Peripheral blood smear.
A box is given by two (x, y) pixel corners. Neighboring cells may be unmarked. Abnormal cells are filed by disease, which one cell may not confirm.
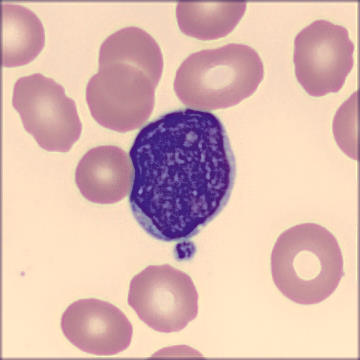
Undifferentiated blast: (126, 105)-(237, 242)